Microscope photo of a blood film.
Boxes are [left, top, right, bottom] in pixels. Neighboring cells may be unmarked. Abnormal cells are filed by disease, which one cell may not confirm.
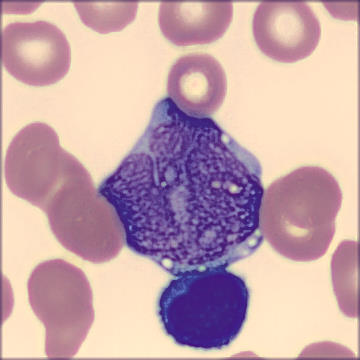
[98, 98, 267, 274]: undifferentiated blast
[153, 265, 245, 353]: lymphocyte